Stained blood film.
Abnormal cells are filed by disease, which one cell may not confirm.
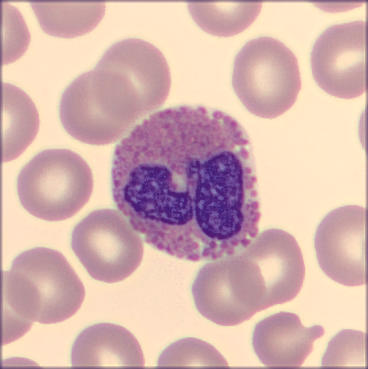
Cell type: eosinophil.